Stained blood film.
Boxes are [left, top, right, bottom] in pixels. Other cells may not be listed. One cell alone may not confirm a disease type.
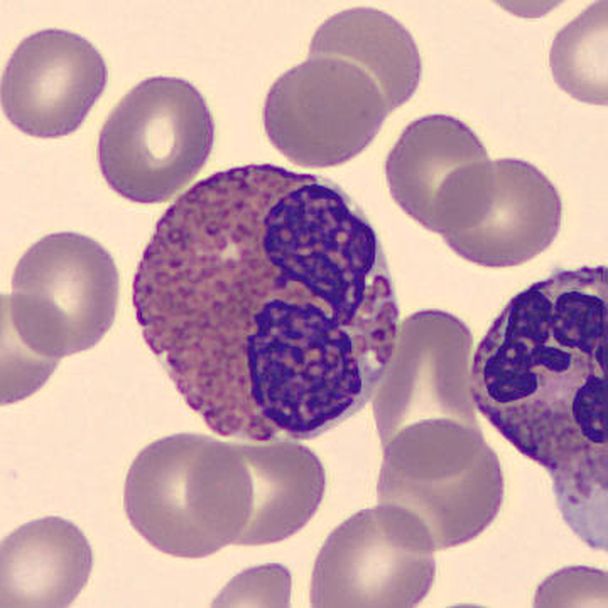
Eosinophil: [130, 159, 402, 447]